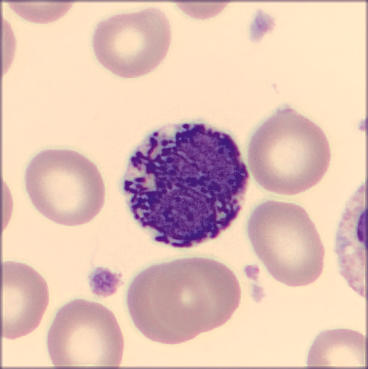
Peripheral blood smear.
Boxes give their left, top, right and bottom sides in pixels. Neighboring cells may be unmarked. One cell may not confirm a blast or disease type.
left=119, top=119, right=249, bottom=248: basophil